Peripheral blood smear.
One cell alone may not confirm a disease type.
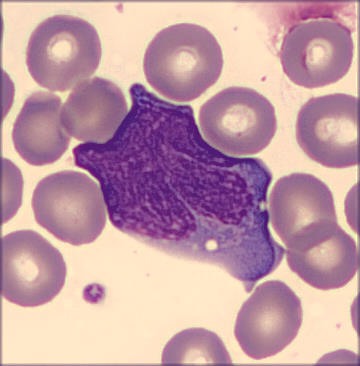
Hyperbasophilic/activated lymphocyte.